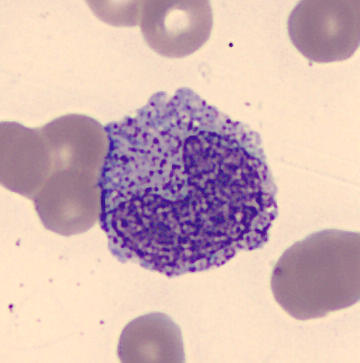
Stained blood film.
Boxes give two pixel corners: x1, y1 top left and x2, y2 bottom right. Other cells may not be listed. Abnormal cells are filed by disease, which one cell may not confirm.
x1=96 y1=84 x2=279 y2=281: metamyelocyte